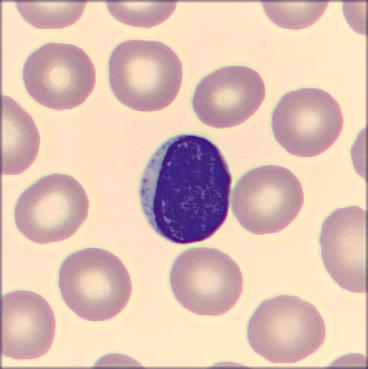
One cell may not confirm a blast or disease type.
Stained blood film.
Classified as a chronic lymphocytic leukemia cell.